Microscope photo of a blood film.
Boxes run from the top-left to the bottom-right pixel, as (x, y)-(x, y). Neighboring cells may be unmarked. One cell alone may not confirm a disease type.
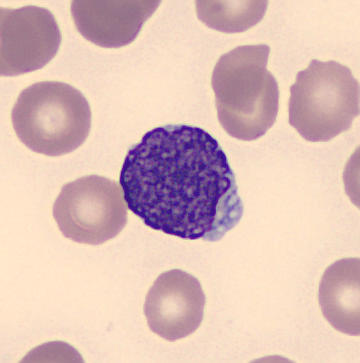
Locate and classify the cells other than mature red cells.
Lymphoblast: (117, 122)-(243, 243)